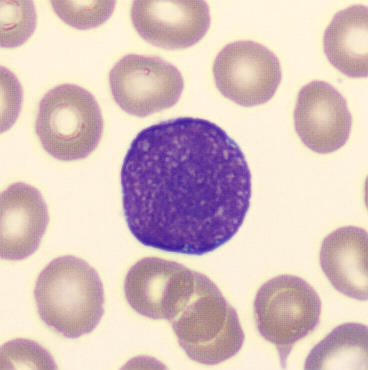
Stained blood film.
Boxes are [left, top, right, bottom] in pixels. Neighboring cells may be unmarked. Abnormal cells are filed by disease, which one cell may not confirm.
[115, 113, 257, 259]: mantle cell lymphoma cell